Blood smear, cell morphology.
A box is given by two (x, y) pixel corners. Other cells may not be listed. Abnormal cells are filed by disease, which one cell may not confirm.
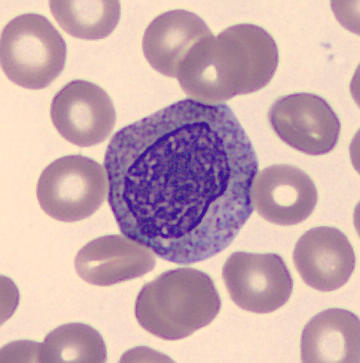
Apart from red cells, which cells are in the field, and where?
Myelocyte: (102, 98)-(260, 266)